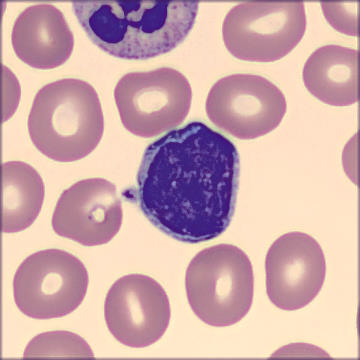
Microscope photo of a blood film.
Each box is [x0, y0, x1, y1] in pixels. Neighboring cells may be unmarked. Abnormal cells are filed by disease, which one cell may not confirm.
Chronic lymphocytic leukemia cell: [136, 119, 242, 244]